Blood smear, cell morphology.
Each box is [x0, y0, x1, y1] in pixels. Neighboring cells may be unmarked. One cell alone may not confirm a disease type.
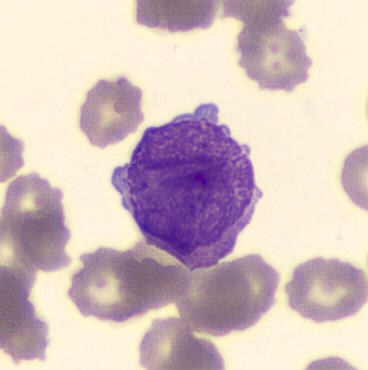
[113, 103, 262, 270]: acute promyelocytic leukemia (AML-M3) cell